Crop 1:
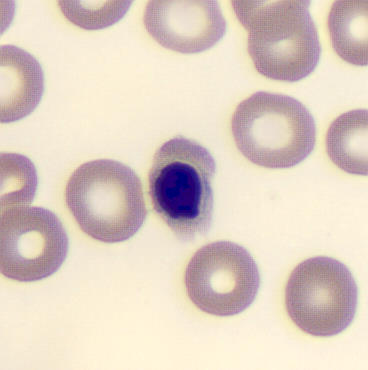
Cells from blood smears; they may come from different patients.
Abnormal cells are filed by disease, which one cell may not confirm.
Erythroblast.
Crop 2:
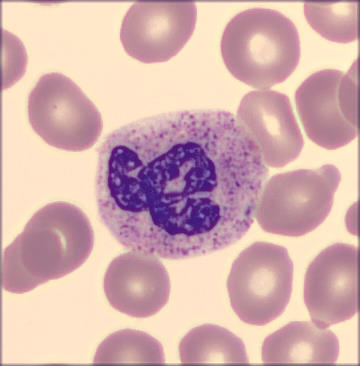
Neutrophil.
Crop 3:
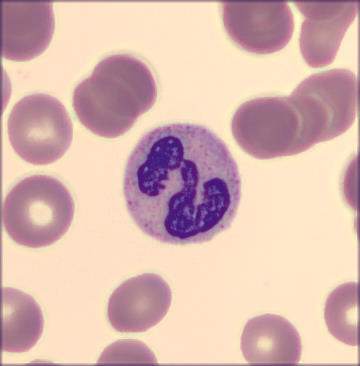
Neutrophil.
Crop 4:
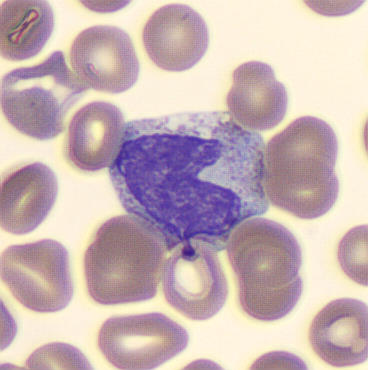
Metamyelocyte.